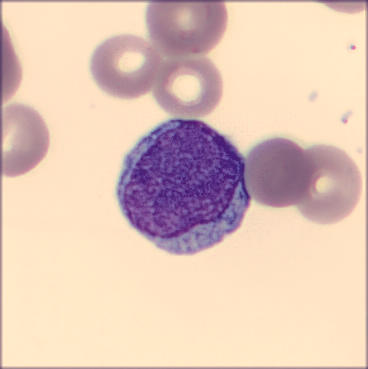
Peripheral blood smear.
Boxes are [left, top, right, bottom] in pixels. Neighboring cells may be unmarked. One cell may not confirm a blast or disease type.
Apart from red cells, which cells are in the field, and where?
Myeloblast: [112, 117, 249, 258]